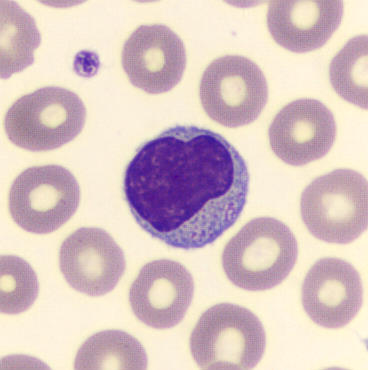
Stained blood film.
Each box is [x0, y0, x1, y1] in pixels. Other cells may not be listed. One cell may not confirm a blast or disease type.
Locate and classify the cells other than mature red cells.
Large granular lymphocyte: [121, 122, 252, 252]